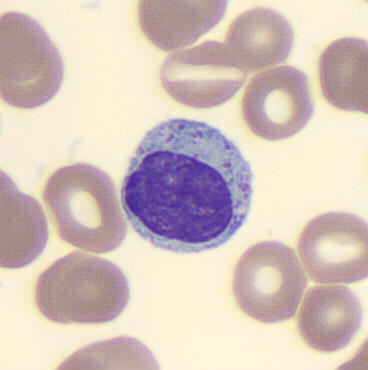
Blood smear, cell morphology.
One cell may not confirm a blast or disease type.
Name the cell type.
Large granular lymphocyte.